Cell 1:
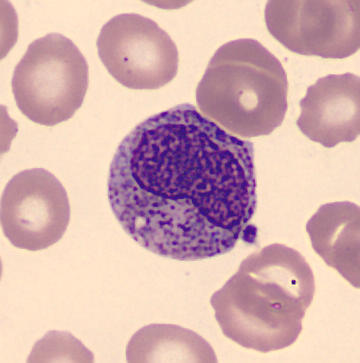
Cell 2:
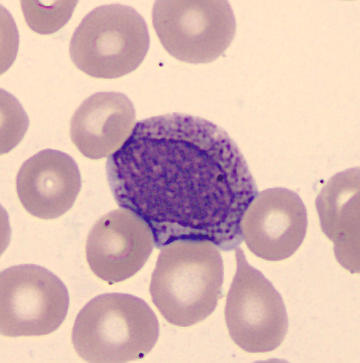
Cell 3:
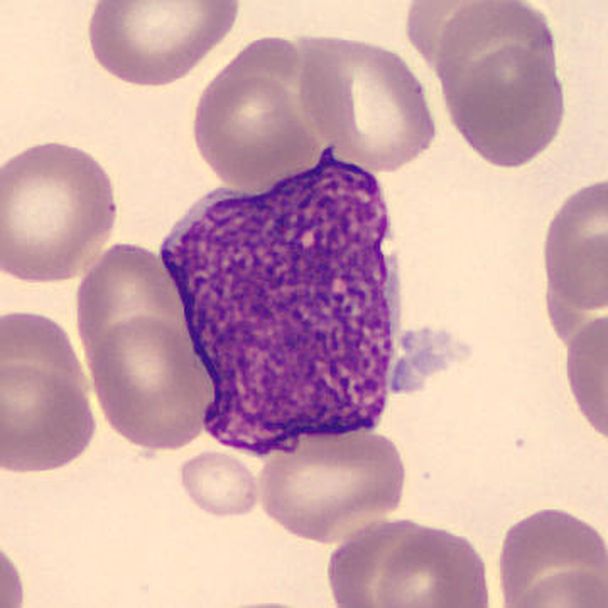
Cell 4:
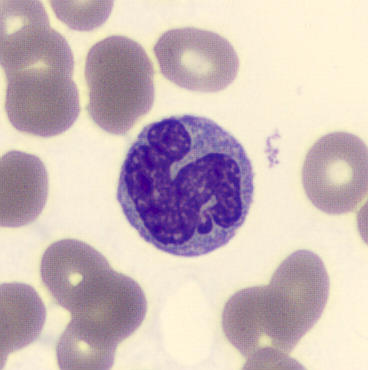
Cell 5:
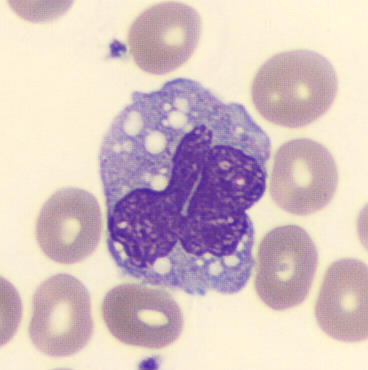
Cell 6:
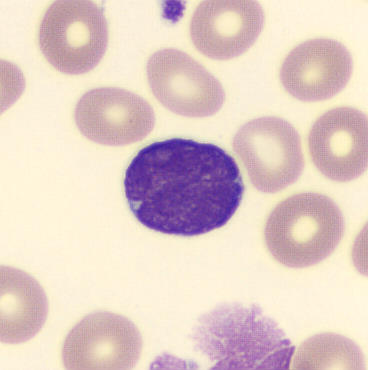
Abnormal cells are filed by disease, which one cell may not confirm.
Cells from blood smears; they may come from different patients.
Cell 1: metamyelocyte
Cell 2: myelocyte
Cell 3: myeloblast
Cell 4: monocyte
Cell 5: monocyte
Cell 6: mantle cell lymphoma cell